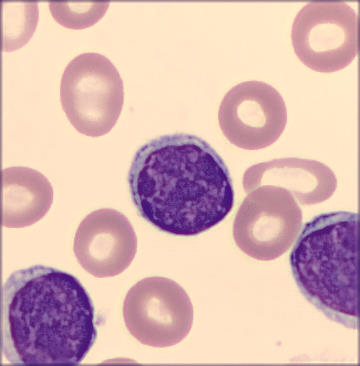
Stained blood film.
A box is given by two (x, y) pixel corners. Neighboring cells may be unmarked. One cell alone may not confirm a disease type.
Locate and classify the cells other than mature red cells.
Chronic lymphocytic leukemia cell: (1, 262)-(97, 366)
Chronic lymphocytic leukemia cell: (126, 132)-(234, 237)
Chronic lymphocytic leukemia cell: (288, 209)-(359, 330)
3 cells are marked: chronic lymphocytic leukemia cell (3).